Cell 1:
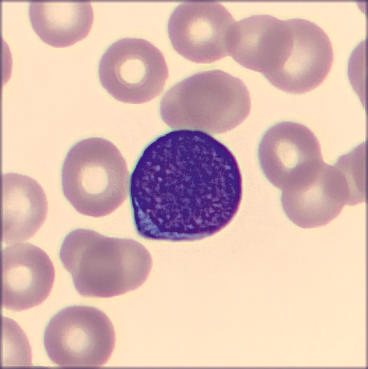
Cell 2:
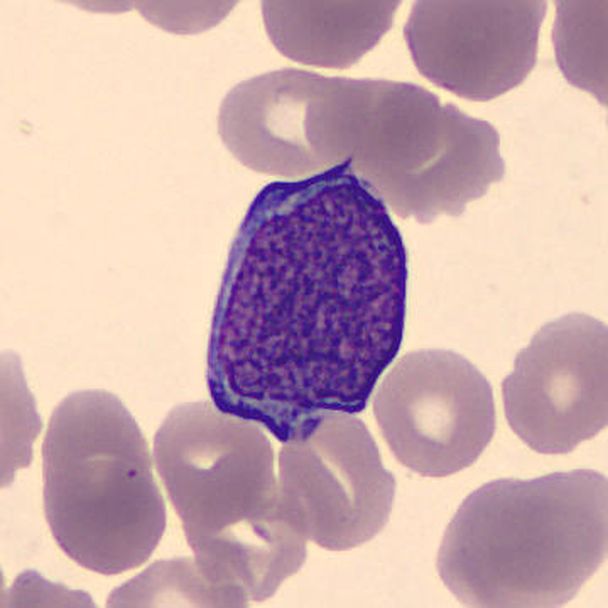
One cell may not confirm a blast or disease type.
Cells from blood smears; they may come from different patients.
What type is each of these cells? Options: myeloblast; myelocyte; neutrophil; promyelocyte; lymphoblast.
Cell 1: lymphoblast
Cell 2: myeloblast